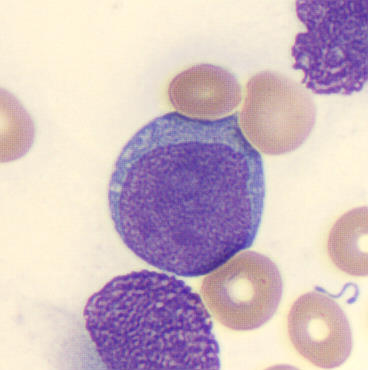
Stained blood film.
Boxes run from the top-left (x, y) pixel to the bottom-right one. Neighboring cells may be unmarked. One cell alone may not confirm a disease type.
Lysed cell: (65, 292) to (234, 370)
Myeloblast: (105, 106) to (269, 279)
Lysed cell: (270, 2) to (355, 113)
3 cells are marked: lysed cell (2) and myeloblast (1).